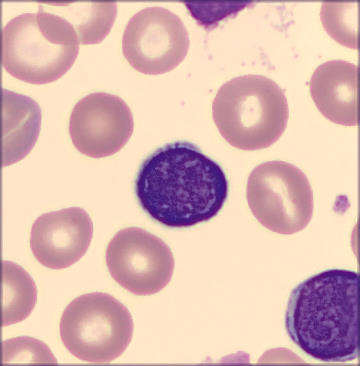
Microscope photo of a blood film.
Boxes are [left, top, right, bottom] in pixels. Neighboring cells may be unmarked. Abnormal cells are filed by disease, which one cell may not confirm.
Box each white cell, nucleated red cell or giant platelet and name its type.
Chronic lymphocytic leukemia cell: [134, 139, 230, 229]
Chronic lymphocytic leukemia cell: [283, 266, 359, 363]